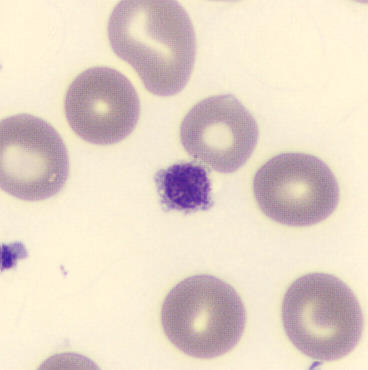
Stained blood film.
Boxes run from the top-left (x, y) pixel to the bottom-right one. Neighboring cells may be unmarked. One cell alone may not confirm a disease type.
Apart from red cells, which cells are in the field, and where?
Giant platelet: (148, 152) to (209, 219)